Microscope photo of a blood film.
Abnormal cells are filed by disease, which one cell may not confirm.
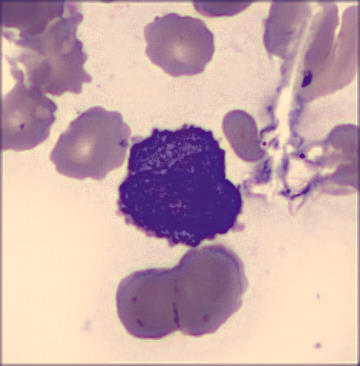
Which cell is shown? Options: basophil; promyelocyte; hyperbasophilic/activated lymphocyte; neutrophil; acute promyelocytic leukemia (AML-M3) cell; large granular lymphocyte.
Acute promyelocytic leukemia (AML-M3) cell.